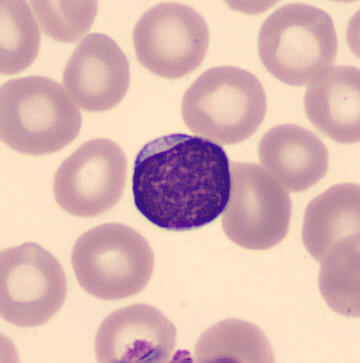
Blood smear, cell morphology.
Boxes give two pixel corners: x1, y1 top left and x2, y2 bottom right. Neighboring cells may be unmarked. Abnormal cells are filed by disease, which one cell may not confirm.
Chronic lymphocytic leukemia cell: x1=131 y1=130 x2=231 y2=232